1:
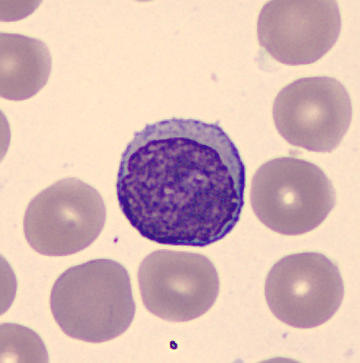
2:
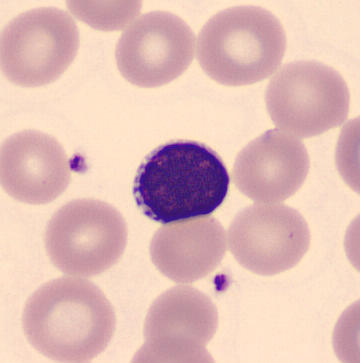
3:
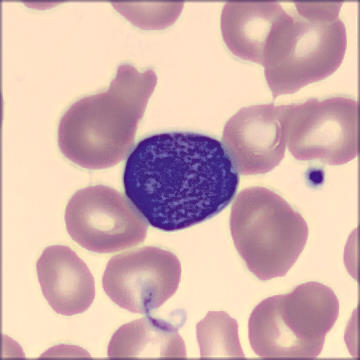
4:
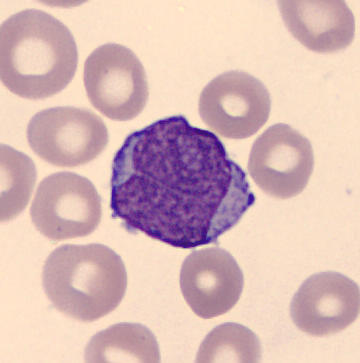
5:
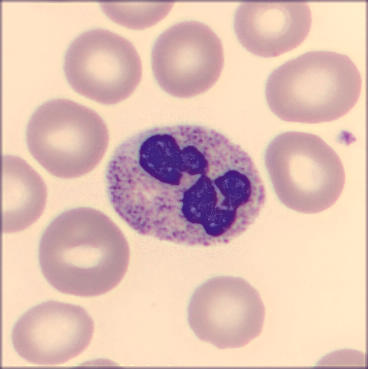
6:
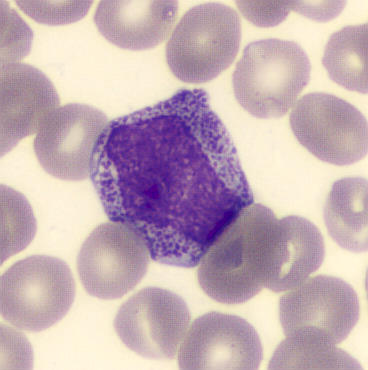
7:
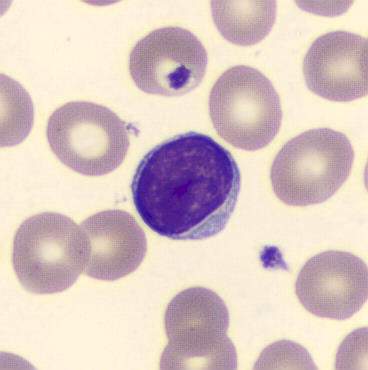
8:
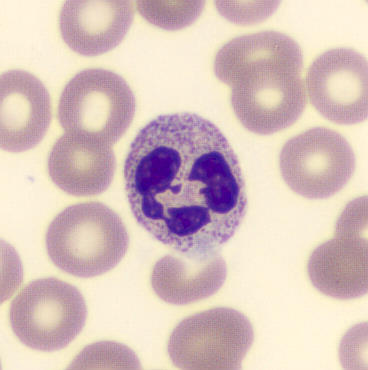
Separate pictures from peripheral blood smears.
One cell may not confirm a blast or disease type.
1: chronic lymphocytic leukemia cell
2: chronic lymphocytic leukemia cell
3: undifferentiated blast
4: lymphoblast
5: neutrophil
6: myelocyte
7: chronic lymphocytic leukemia cell
8: neutrophil